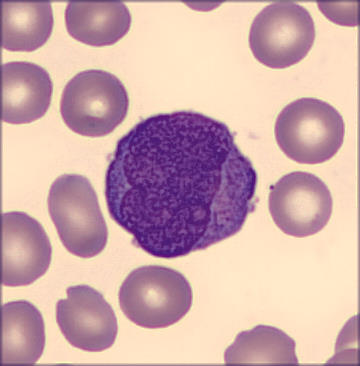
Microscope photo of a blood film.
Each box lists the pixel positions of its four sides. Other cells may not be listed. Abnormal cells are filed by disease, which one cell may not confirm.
Acute promyelocytic leukemia (AML-M3) cell: left=101, top=108, right=255, bottom=259